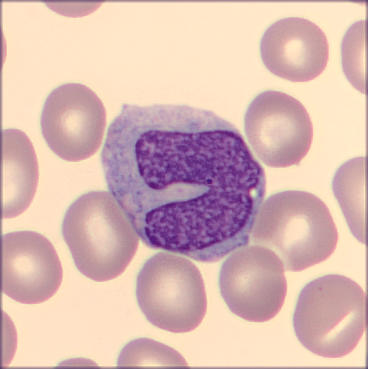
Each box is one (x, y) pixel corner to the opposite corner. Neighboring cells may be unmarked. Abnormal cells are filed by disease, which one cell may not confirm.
Blood smear, cell morphology.
Monocyte: (101, 100) to (264, 264)